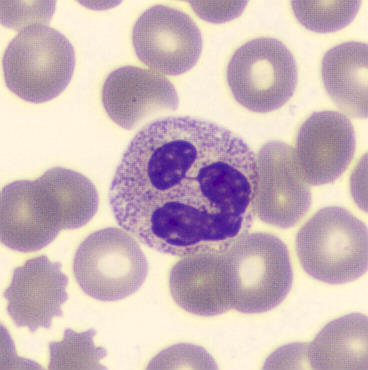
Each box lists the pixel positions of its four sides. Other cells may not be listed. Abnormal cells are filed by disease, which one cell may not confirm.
Microscope photo of a blood film.
Neutrophil: left=104, top=114, right=259, bottom=260